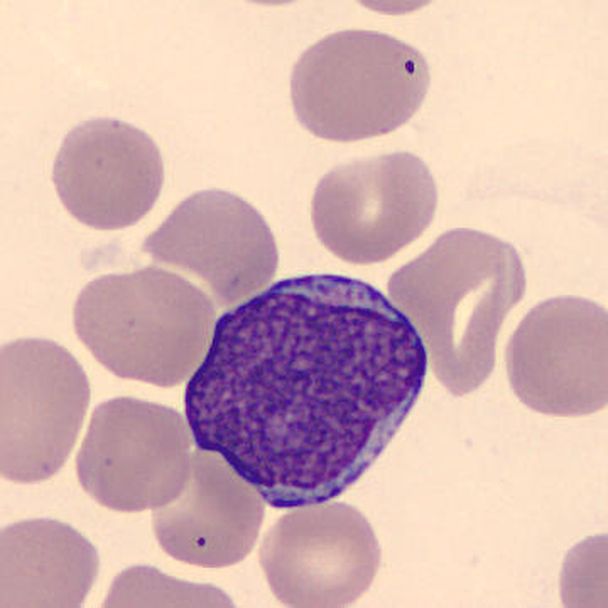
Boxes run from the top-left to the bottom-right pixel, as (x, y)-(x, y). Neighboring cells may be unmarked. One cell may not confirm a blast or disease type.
Peripheral blood smear.
Myeloblast: (183, 267)-(428, 507)